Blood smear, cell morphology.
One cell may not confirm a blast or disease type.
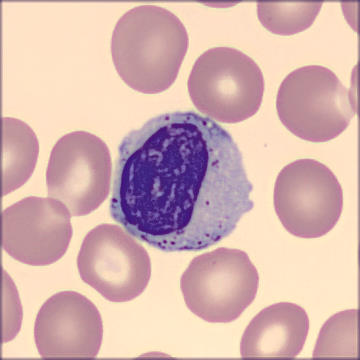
Large granular lymphocyte.